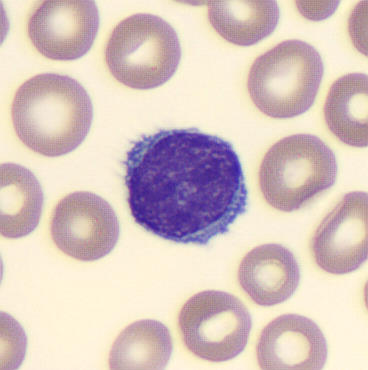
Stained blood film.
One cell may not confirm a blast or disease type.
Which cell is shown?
This is a chronic lymphocytic leukemia cell.